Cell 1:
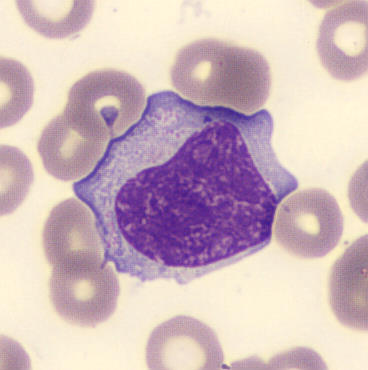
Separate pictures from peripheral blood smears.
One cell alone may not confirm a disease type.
Hyperbasophilic/activated lymphocyte.
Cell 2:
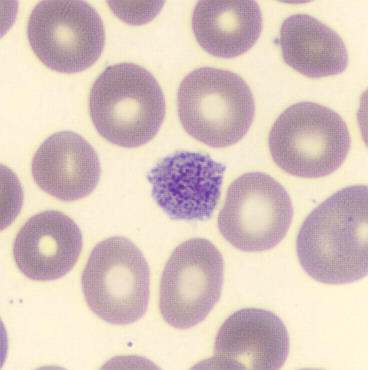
Giant platelet.
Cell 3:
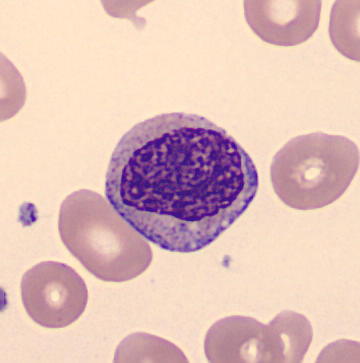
Myelocyte.
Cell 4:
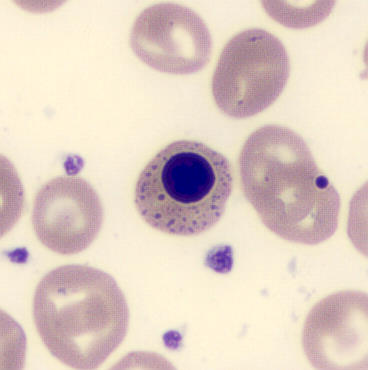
Erythroblast.
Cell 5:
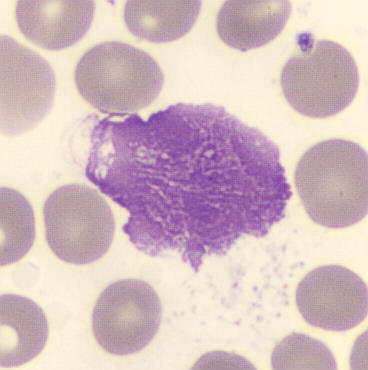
Lysed cell.
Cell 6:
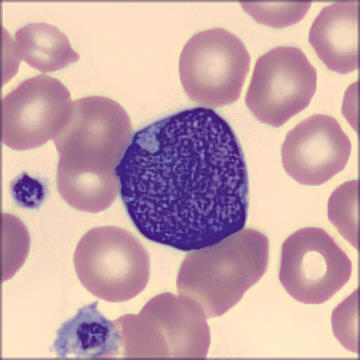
Myeloblast.